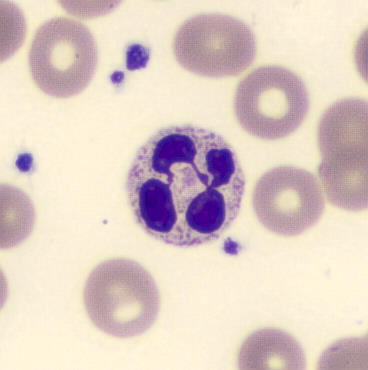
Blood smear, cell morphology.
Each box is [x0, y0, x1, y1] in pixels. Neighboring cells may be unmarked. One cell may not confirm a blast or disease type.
Neutrophil: [125, 122, 247, 250]